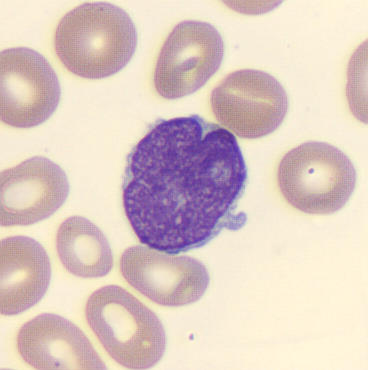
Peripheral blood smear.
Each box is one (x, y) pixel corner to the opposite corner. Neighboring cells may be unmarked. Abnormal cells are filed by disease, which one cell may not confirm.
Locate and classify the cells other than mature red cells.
Mantle cell lymphoma cell: (118, 107) to (252, 257)